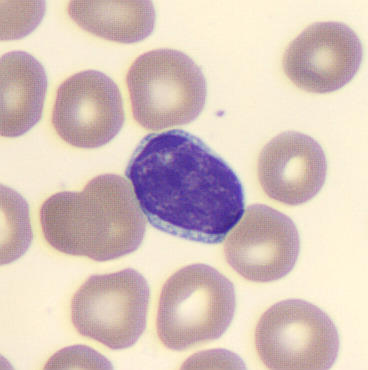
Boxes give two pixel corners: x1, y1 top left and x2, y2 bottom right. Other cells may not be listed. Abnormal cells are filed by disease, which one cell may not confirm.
Microscope photo of a blood film.
Chronic lymphocytic leukemia cell: x1=125 y1=125 x2=247 y2=246